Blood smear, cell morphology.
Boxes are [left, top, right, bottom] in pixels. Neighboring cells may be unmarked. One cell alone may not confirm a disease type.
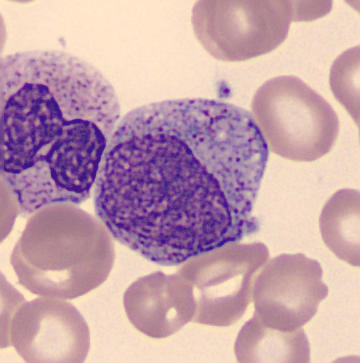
Monocyte: [92, 94, 270, 265]